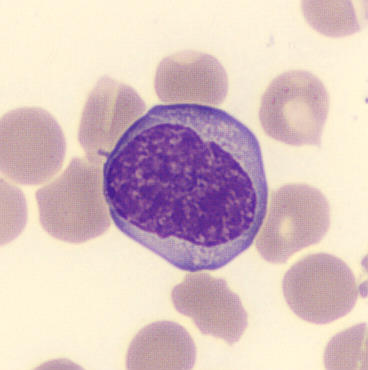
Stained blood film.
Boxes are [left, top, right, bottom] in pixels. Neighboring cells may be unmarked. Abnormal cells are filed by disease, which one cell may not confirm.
[100, 102, 271, 273]: hyperbasophilic/activated lymphocyte